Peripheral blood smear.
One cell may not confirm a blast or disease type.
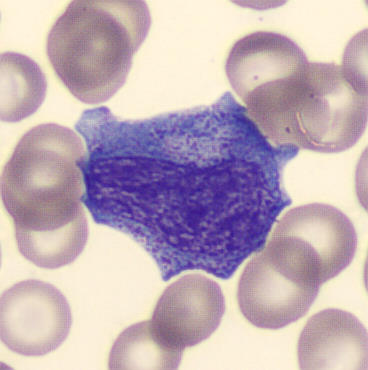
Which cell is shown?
Promyelocyte.